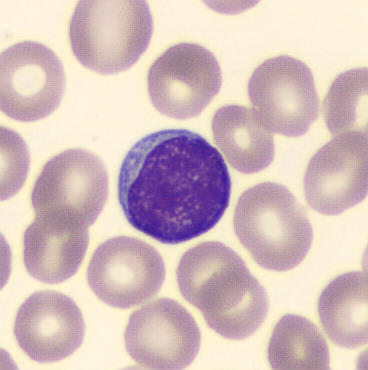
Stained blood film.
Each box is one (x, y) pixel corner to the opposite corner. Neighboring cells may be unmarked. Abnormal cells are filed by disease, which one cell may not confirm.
(114, 124) to (233, 246): marginal zone lymphoma cell